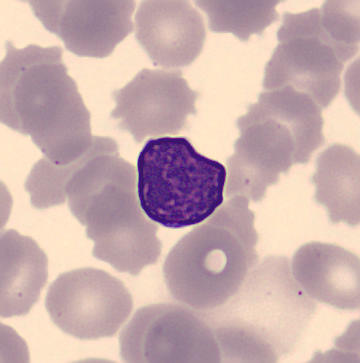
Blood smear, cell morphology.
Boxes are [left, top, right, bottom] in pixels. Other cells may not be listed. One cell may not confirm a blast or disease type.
Follicular lymphoma cell: [135, 134, 225, 228]